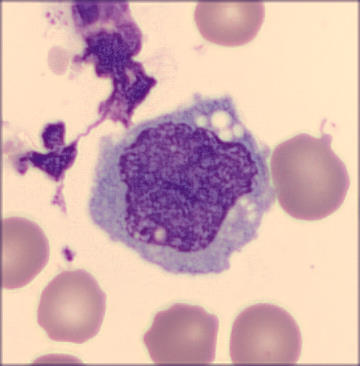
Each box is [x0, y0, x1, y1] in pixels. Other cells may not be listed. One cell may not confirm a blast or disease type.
Stained blood film.
Monocyte: [86, 95, 275, 277]